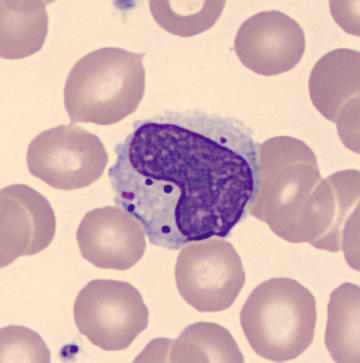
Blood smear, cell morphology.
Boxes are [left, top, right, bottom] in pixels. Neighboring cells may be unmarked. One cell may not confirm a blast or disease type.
Large granular lymphocyte: [108, 104, 259, 251]